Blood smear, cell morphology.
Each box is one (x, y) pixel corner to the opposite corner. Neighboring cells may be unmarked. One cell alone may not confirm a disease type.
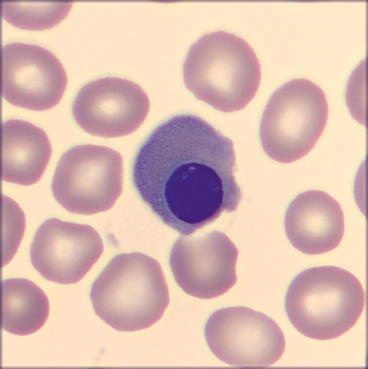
Erythroblast: (130, 112) to (240, 234)